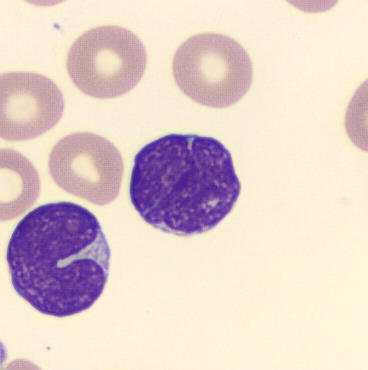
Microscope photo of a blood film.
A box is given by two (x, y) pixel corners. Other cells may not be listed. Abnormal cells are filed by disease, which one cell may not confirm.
Mantle cell lymphoma cell: (5, 199)-(113, 318)
Mantle cell lymphoma cell: (127, 129)-(242, 237)